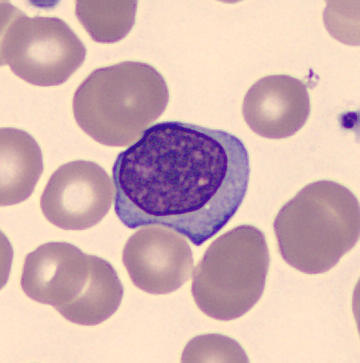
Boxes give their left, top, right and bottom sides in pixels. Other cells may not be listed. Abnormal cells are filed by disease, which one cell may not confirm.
Blood smear, cell morphology.
Hyperbasophilic/activated lymphocyte: left=108, top=118, right=250, bottom=247